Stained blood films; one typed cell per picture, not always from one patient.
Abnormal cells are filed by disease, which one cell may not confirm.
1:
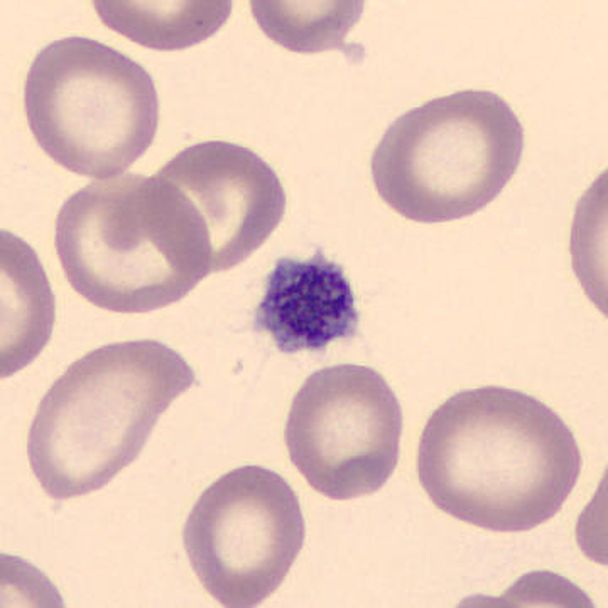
Giant platelet.
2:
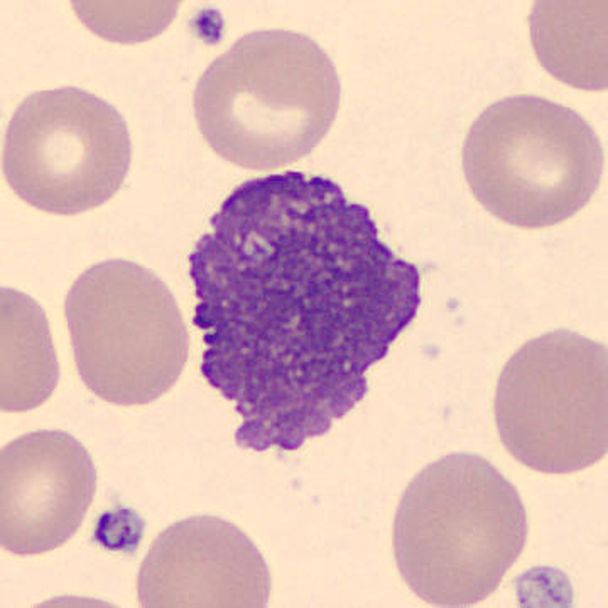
Lysed cell.
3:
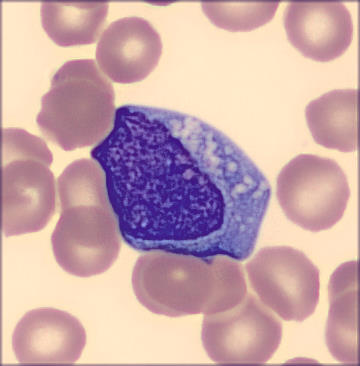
Myeloblast.